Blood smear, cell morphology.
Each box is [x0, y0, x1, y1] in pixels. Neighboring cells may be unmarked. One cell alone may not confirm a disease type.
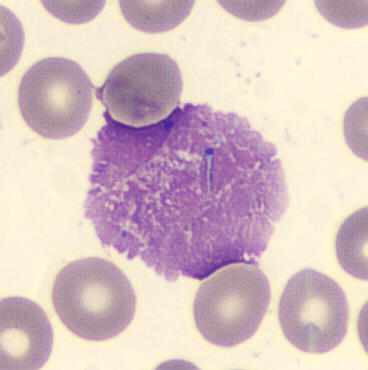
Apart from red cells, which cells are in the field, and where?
Lysed cell: [80, 100, 290, 282]